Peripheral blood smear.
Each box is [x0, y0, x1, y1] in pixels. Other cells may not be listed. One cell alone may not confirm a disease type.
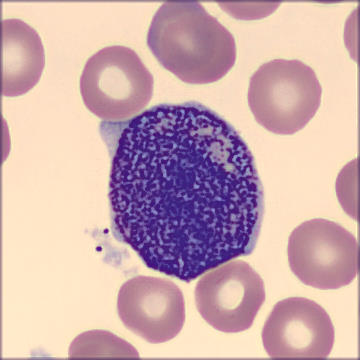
Promyelocyte: [101, 98, 268, 283]